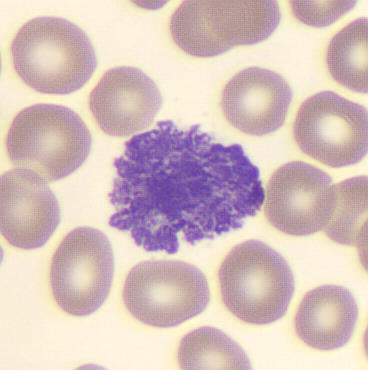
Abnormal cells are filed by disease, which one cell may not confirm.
Blood smear, cell morphology.
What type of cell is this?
This is a lysed cell.